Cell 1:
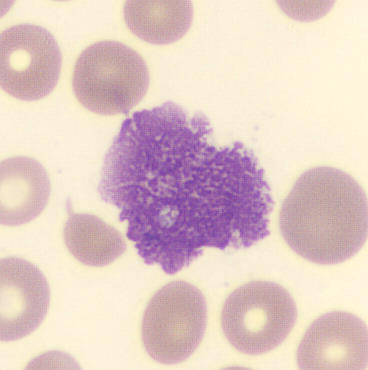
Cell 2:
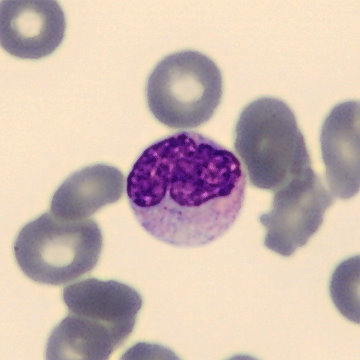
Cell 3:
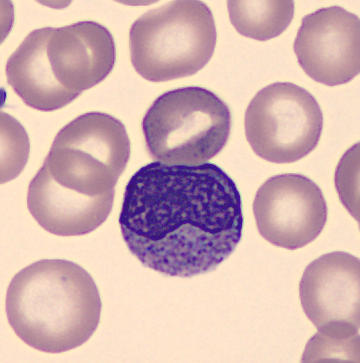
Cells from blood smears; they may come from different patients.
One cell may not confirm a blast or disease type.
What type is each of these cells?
Cell 1: lysed cell
Cell 2: neutrophil
Cell 3: metamyelocyte